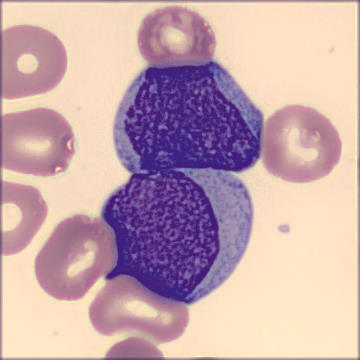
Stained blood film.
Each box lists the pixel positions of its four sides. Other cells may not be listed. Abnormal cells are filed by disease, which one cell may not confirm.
Undifferentiated blast: left=98, top=168, right=254, bottom=305
Undifferentiated blast: left=112, top=57, right=265, bottom=178